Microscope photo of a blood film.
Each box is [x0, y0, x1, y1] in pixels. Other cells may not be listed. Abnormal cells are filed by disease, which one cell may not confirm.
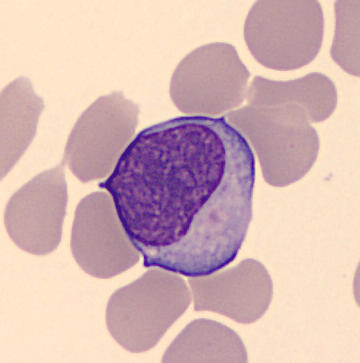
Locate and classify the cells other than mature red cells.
Hyperbasophilic/activated lymphocyte: [104, 113, 257, 278]